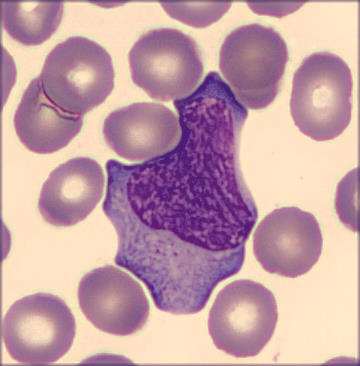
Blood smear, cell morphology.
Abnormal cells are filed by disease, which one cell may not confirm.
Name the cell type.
This is a hyperbasophilic/activated lymphocyte.